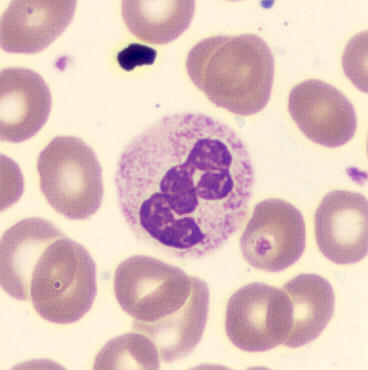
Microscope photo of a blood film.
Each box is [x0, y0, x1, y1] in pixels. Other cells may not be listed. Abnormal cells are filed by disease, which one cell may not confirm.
[114, 109, 256, 260]: neutrophil